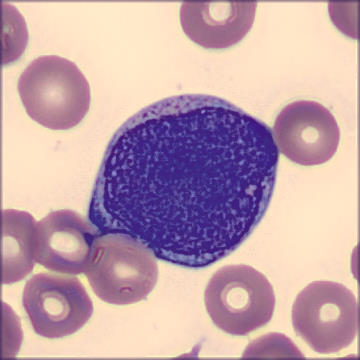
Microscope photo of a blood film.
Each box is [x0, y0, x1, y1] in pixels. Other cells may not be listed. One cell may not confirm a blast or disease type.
Acute promyelocytic leukemia (AML-M3) cell: [87, 91, 281, 271]